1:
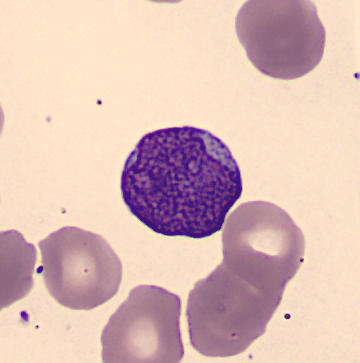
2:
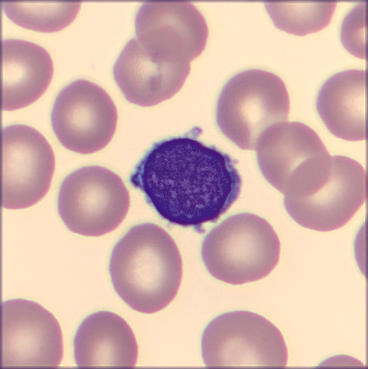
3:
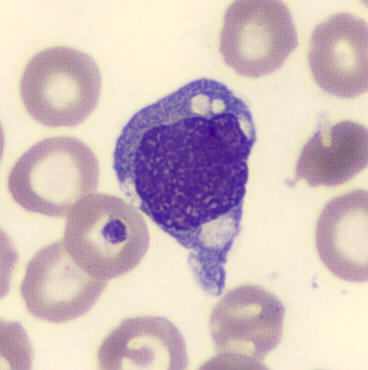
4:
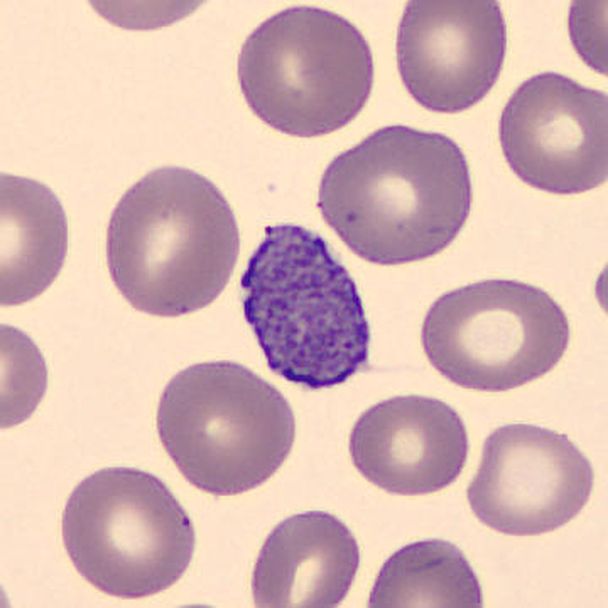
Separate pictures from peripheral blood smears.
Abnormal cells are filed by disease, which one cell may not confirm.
1: monoblast
2: lymphocyte
3: monocyte
4: giant platelet